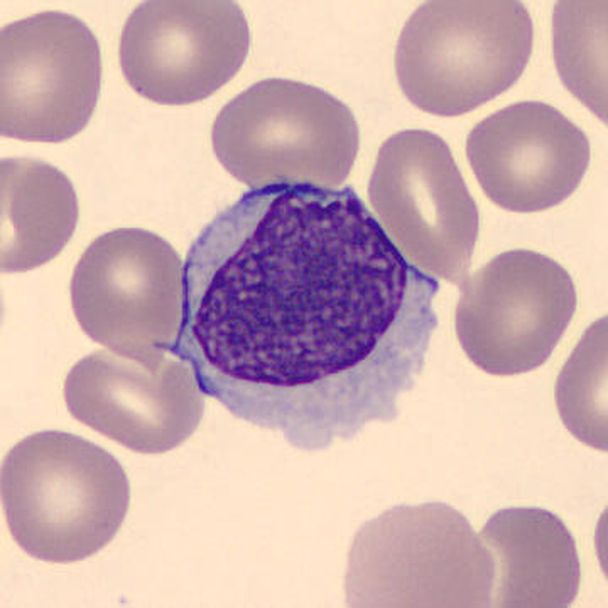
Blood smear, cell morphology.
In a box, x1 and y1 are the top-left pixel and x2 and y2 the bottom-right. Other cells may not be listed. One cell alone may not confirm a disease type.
Marginal zone lymphoma cell: x1=177 y1=173 x2=437 y2=451